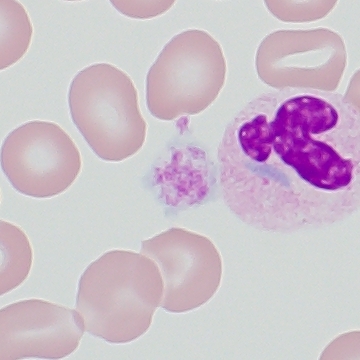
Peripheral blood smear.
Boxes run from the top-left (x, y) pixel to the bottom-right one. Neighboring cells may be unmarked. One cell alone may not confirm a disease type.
Giant platelet: (127, 128) to (273, 283)